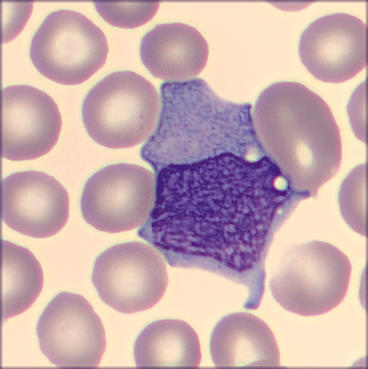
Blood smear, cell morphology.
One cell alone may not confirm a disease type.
The cell is a monocyte.